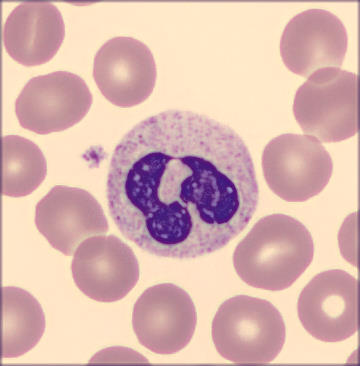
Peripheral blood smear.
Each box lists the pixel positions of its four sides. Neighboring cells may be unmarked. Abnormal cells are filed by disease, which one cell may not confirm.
left=105, top=108, right=259, bottom=261: neutrophil